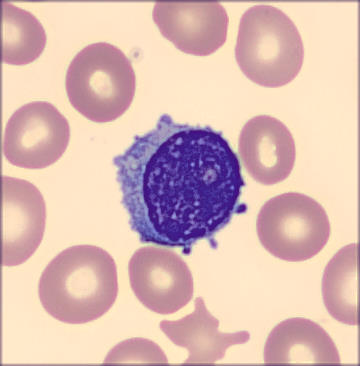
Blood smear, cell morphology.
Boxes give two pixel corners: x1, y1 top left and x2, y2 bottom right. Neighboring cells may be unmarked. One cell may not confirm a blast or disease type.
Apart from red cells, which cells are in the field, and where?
Lymphocyte: x1=112 y1=115 x2=244 y2=254